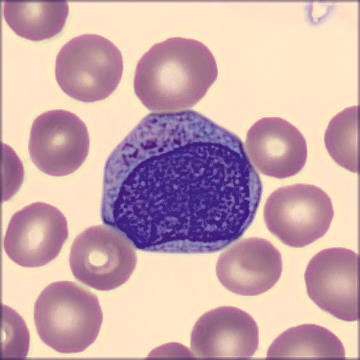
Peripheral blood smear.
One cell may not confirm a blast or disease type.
The cell is an acute promyelocytic leukemia (AML-M3) cell.